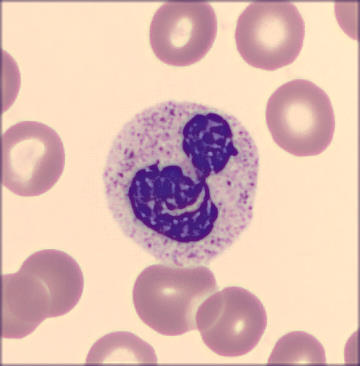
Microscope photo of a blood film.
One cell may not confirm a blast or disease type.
Classified as a neutrophil.